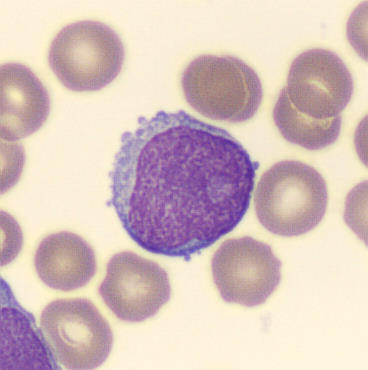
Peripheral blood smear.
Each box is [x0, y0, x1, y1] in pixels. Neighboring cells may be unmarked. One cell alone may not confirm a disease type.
Undifferentiated blast: [0, 265, 62, 369]
Undifferentiated blast: [105, 106, 258, 260]